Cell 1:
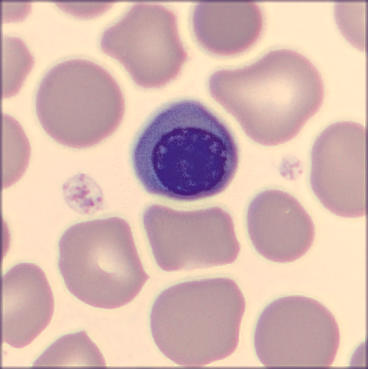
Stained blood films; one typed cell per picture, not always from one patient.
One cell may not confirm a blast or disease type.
Erythroblast.
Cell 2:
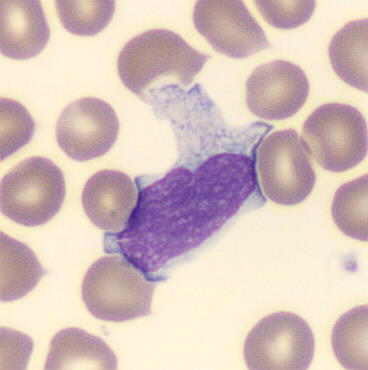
Hyperbasophilic/activated lymphocyte.
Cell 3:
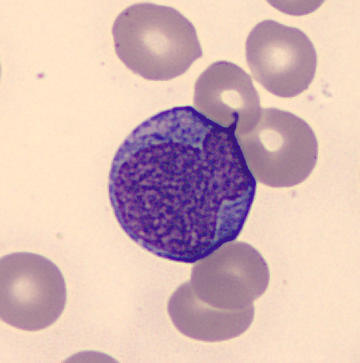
Myeloblast.
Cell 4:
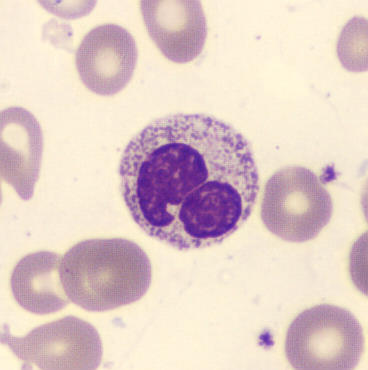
Neutrophil.